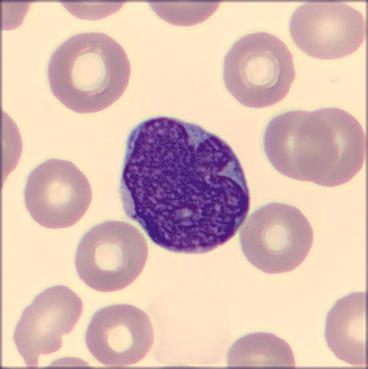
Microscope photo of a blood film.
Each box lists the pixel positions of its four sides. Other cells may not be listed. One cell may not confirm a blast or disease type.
Lymphoblast: left=116, top=115, right=252, bottom=256